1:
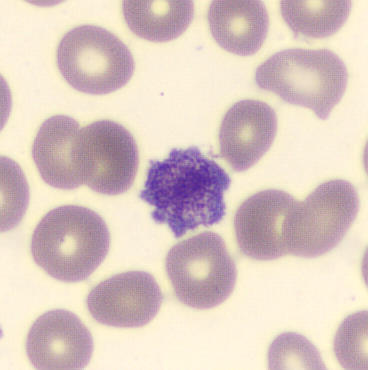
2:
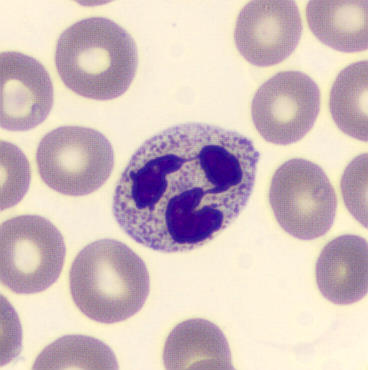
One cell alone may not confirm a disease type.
Stained blood films; one typed cell per picture, not always from one patient.
1: giant platelet
2: neutrophil